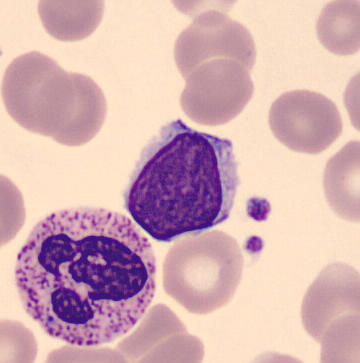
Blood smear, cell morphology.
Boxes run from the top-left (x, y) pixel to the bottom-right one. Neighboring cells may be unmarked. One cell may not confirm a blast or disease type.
(11, 205) to (156, 349): neutrophil
(123, 118) to (239, 242): marginal zone lymphoma cell